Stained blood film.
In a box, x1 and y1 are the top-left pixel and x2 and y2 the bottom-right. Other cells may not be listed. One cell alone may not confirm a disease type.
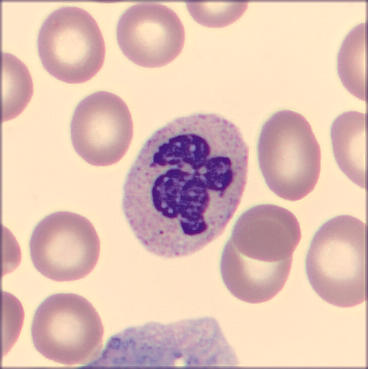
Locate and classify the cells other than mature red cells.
Neutrophil: x1=121 y1=112 x2=250 y2=260